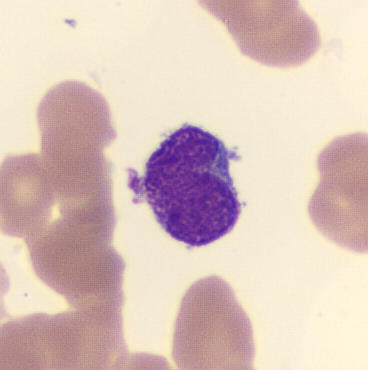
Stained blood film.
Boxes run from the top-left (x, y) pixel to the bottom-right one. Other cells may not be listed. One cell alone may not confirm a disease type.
(142, 119) to (243, 252): acute promyelocytic leukemia (AML-M3) cell